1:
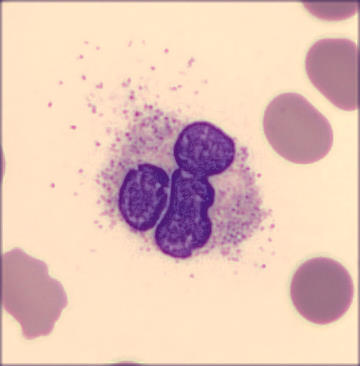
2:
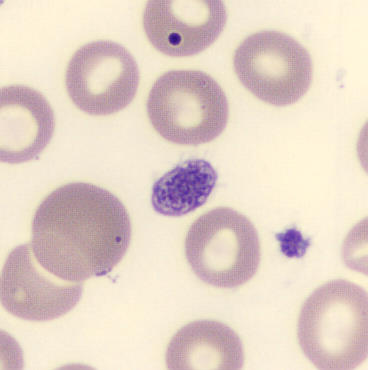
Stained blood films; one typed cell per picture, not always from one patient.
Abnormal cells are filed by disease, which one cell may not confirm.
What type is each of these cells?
1: lysed cell
2: giant platelet